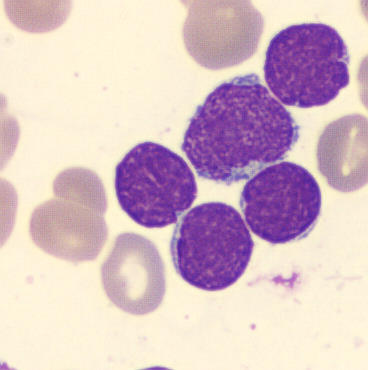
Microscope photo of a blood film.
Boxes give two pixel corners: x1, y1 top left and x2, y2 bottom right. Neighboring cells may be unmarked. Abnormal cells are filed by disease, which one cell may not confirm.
5 cells are marked: follicular lymphoma cell (5).
Follicular lymphoma cell: x1=112 y1=138 x2=196 y2=228
Follicular lymphoma cell: x1=169 y1=199 x2=255 y2=291
Follicular lymphoma cell: x1=182 y1=71 x2=298 y2=184
Follicular lymphoma cell: x1=239 y1=161 x2=324 y2=243
Follicular lymphoma cell: x1=262 y1=22 x2=350 y2=108